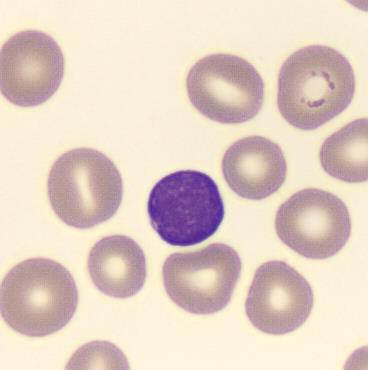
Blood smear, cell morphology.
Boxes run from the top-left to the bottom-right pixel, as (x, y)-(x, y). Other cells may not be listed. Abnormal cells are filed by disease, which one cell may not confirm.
Follicular lymphoma cell: (143, 166)-(226, 247)